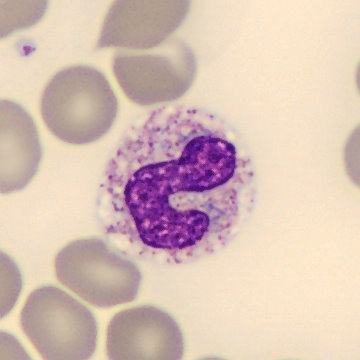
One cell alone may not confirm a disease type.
Stained blood film.
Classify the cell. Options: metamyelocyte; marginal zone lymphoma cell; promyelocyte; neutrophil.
The cell is a neutrophil.